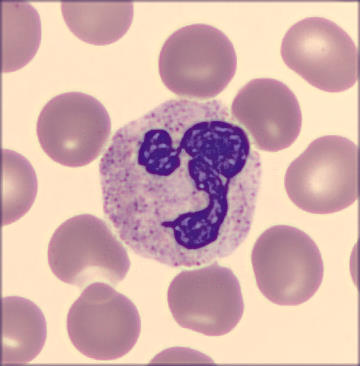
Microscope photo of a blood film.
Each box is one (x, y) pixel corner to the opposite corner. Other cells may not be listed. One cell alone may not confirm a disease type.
Neutrophil: (97, 97) to (262, 269)